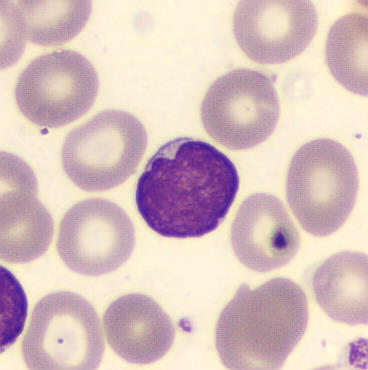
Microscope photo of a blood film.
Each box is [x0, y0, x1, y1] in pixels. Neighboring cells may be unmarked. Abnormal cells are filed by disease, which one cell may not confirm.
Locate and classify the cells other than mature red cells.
Mantle cell lymphoma cell: [134, 135, 241, 240]